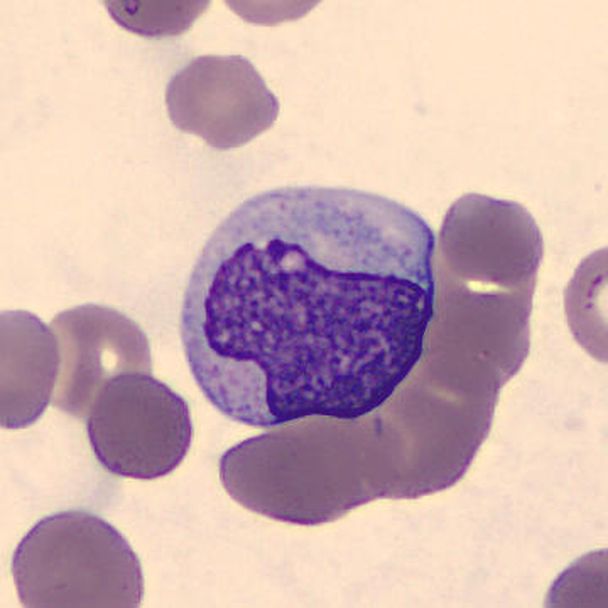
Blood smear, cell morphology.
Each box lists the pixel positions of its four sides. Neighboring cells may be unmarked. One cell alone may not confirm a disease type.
left=179, top=181, right=436, bottom=426: hyperbasophilic/activated lymphocyte